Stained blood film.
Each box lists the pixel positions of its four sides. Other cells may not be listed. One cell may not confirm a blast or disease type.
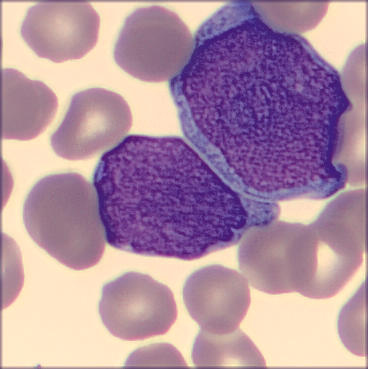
Myeloblast: left=89, top=132, right=274, bottom=261
Myeloblast: left=169, top=14, right=354, bottom=203